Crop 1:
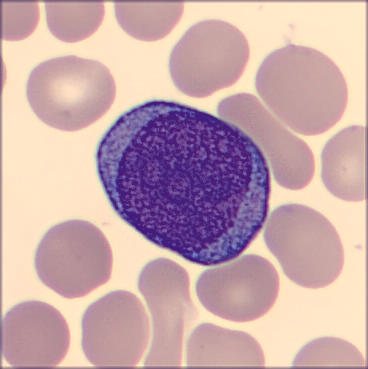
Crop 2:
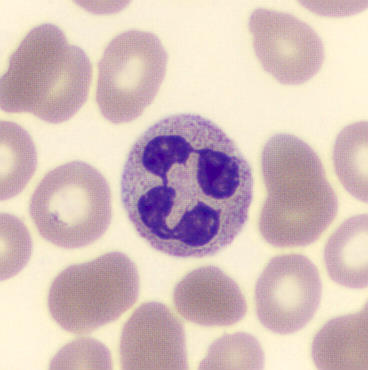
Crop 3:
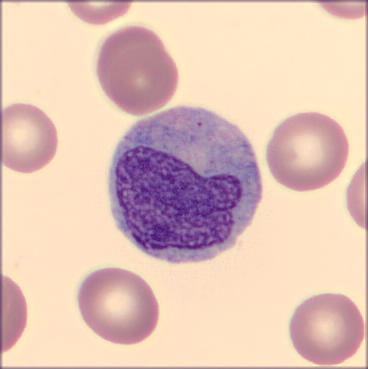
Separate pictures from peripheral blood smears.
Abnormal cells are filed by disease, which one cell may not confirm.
Crop 1: myeloblast
Crop 2: neutrophil
Crop 3: monocyte